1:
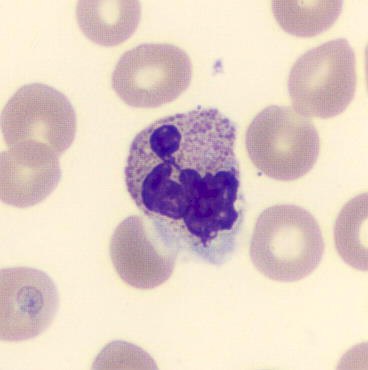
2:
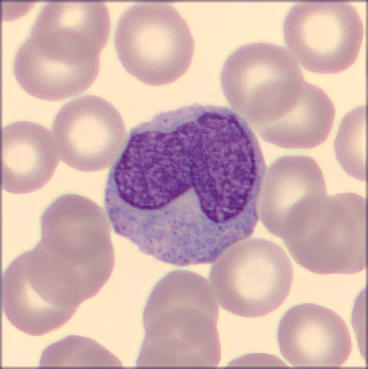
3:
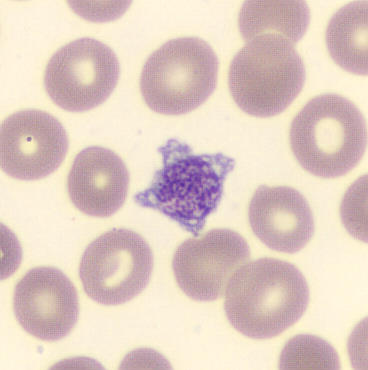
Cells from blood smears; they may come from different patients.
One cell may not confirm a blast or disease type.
1: neutrophil
2: monocyte
3: giant platelet